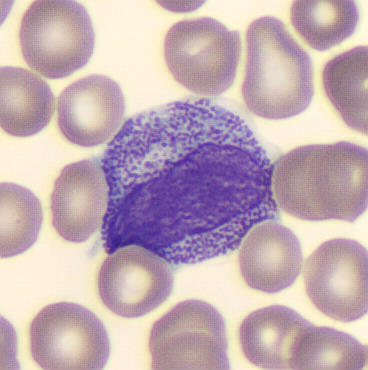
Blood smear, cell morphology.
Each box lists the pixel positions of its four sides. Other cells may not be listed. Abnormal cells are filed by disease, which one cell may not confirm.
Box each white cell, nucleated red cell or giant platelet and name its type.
Promyelocyte: left=87, top=90, right=284, bottom=270